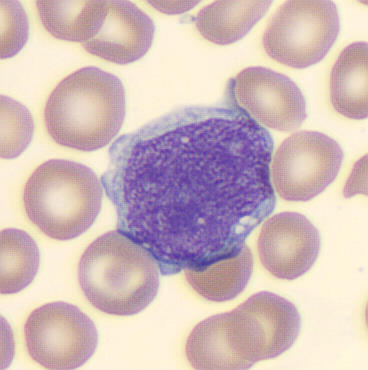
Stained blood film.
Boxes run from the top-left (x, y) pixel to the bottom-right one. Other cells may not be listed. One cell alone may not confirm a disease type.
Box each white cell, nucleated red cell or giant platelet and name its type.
Mantle cell lymphoma cell: (103, 97) to (279, 278)